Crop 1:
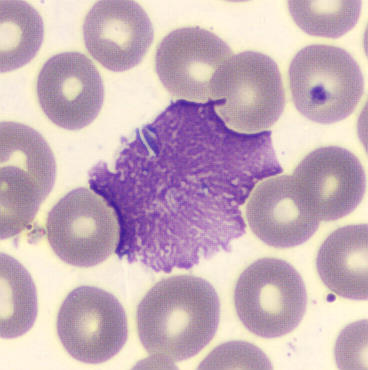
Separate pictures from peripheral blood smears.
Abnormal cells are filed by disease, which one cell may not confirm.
Lysed cell.
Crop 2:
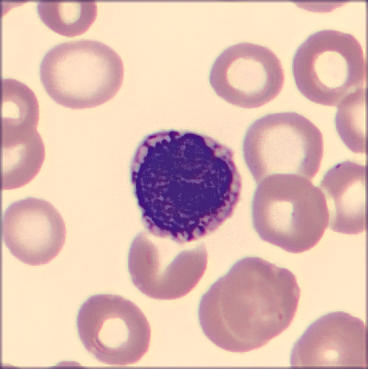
Basophil.